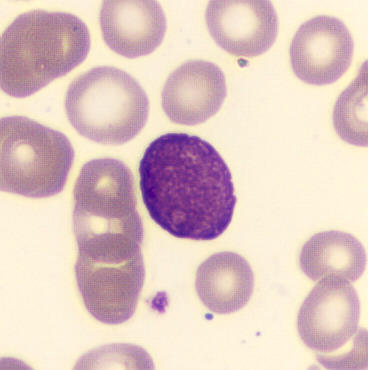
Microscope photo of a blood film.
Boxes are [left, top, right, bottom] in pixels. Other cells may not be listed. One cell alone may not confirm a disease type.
Lymphoblast: [137, 128, 239, 242]